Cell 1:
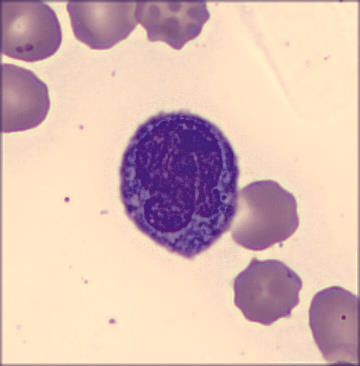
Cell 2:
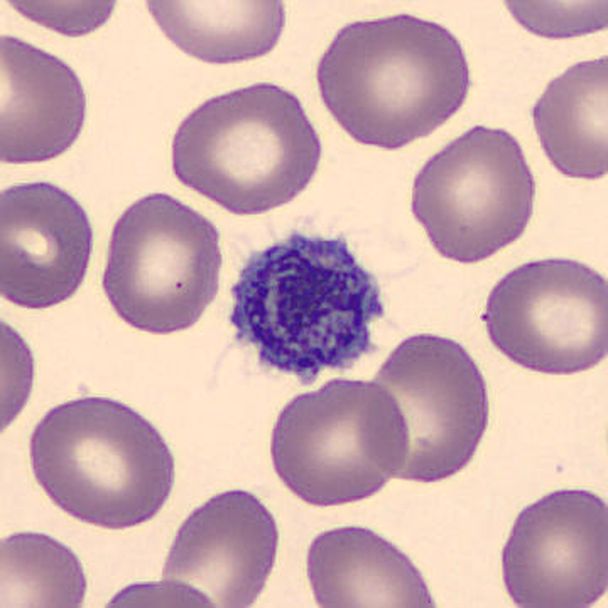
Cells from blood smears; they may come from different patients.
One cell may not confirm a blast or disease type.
Cell 1: acute promyelocytic leukemia (AML-M3) cell
Cell 2: giant platelet